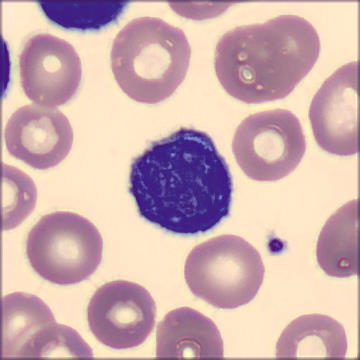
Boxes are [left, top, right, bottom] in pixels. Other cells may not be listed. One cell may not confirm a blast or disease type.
Peripheral blood smear.
Lymphocyte: [126, 124, 235, 236]